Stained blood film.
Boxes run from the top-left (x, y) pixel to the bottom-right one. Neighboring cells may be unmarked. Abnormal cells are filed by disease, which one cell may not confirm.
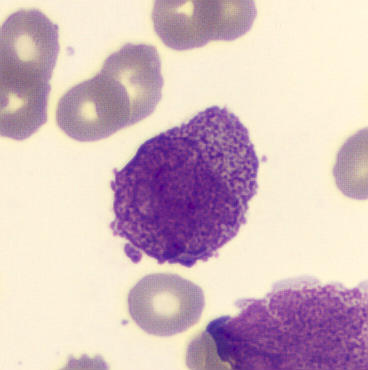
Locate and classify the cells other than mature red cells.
Acute promyelocytic leukemia (AML-M3) cell: (108, 105) to (261, 269)
Lysed cell: (202, 282) to (362, 370)